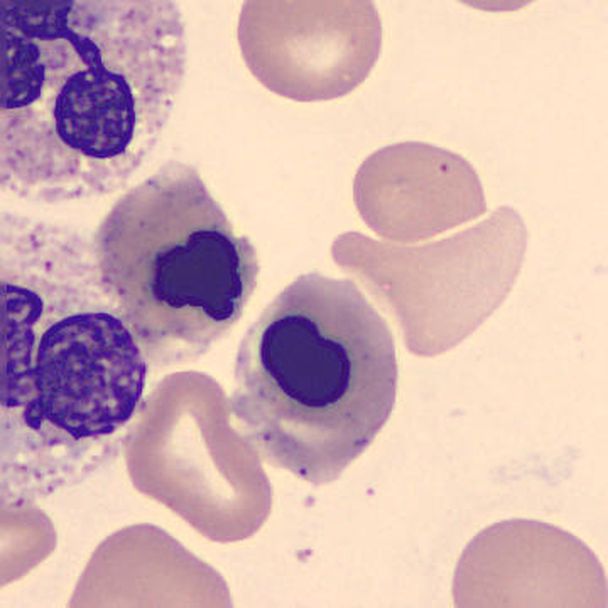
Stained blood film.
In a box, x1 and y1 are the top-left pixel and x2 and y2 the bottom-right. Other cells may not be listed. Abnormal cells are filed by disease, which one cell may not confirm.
x1=94 y1=165 x2=258 y2=365: erythroblast
x1=232 y1=272 x2=398 y2=484: erythroblast